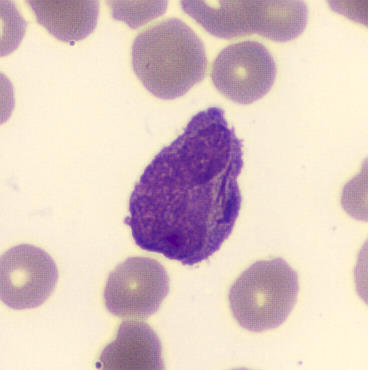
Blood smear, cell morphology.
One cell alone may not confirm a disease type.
Cell type: acute promyelocytic leukemia (AML-M3) cell.